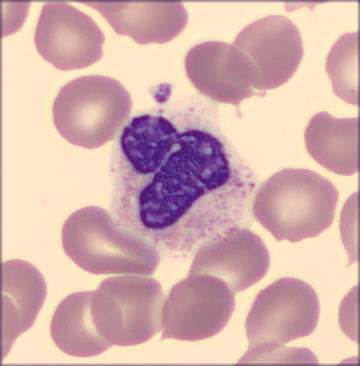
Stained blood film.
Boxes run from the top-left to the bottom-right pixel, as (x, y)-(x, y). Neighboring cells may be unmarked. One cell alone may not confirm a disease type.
Neutrophil: (107, 98)-(253, 255)